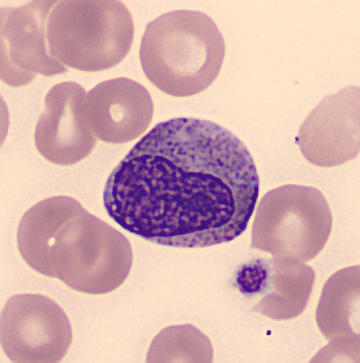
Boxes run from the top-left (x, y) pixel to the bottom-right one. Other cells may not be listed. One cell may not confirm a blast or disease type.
Stained blood film.
(101, 115) to (261, 250): myelocyte